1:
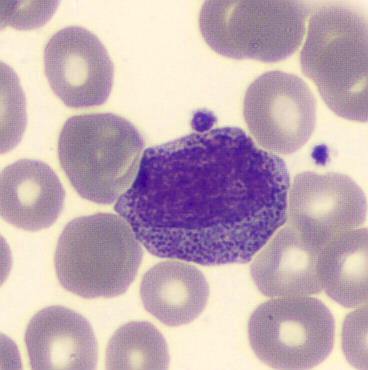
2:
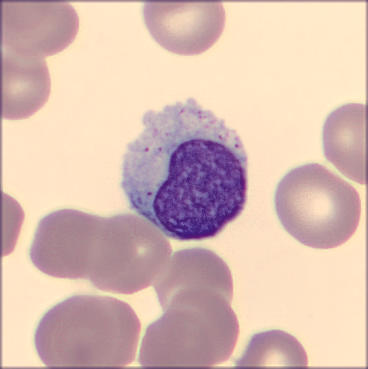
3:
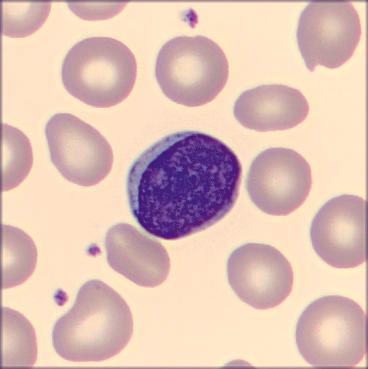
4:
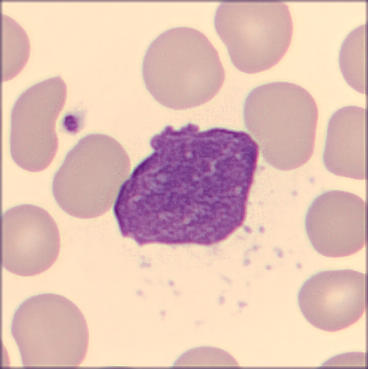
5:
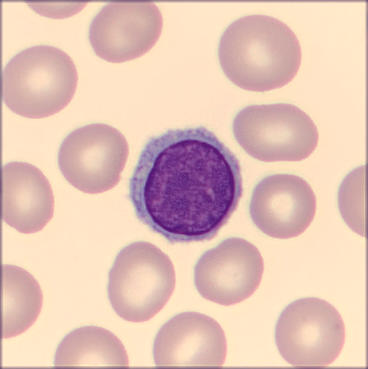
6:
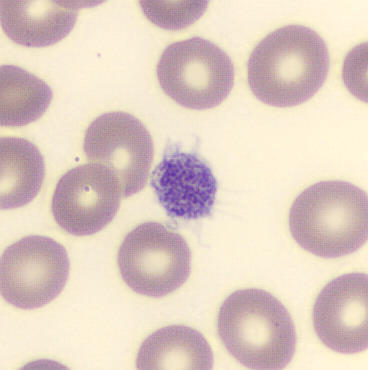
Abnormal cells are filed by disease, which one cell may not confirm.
Separate pictures from peripheral blood smears.
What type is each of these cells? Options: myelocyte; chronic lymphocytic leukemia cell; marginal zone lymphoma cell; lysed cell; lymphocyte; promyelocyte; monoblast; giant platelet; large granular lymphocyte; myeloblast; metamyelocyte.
1: promyelocyte
2: large granular lymphocyte
3: chronic lymphocytic leukemia cell
4: lysed cell
5: lymphocyte
6: giant platelet